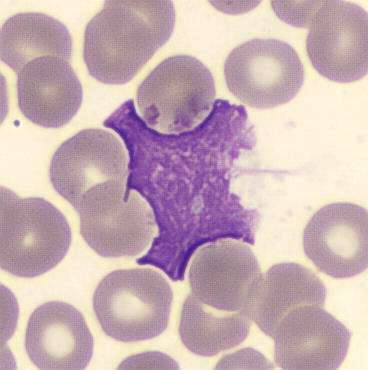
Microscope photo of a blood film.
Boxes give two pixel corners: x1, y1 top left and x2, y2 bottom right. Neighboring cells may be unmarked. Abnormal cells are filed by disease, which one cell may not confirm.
Lysed cell: x1=120 y1=97 x2=265 y2=282